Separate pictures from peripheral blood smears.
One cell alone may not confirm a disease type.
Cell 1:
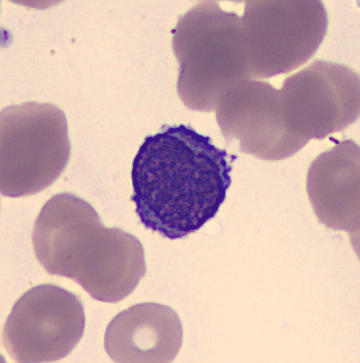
Acute promyelocytic leukemia (AML-M3) cell.
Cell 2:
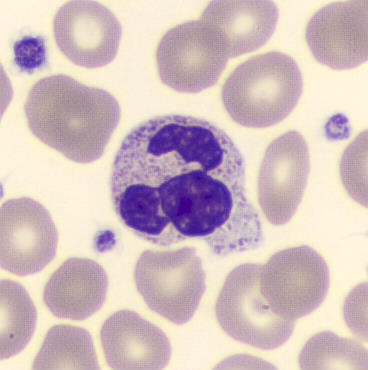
Neutrophil.
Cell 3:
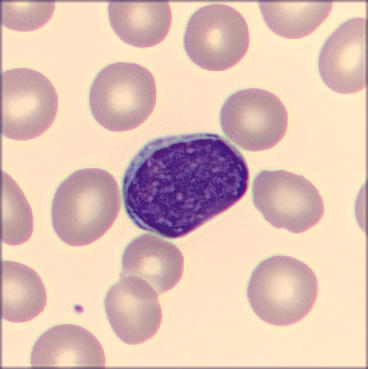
Chronic lymphocytic leukemia cell.
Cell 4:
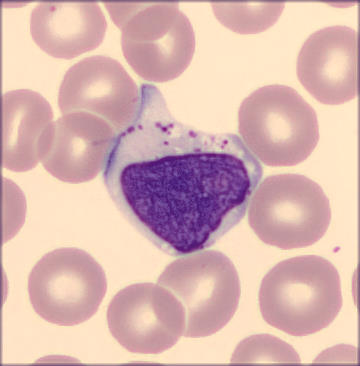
Large granular lymphocyte.
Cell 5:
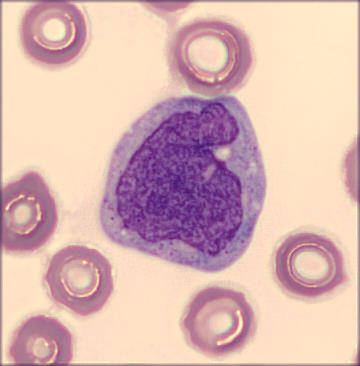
Monocyte.
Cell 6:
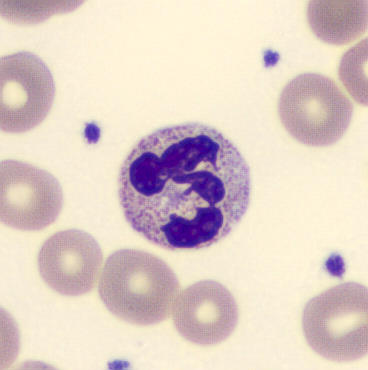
Neutrophil.